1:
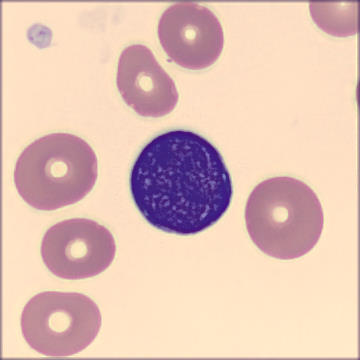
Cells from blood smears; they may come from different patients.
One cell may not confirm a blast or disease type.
Lymphoblast.
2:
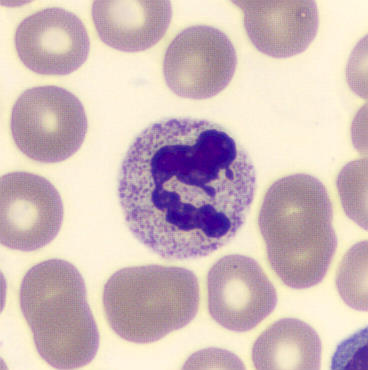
Neutrophil.